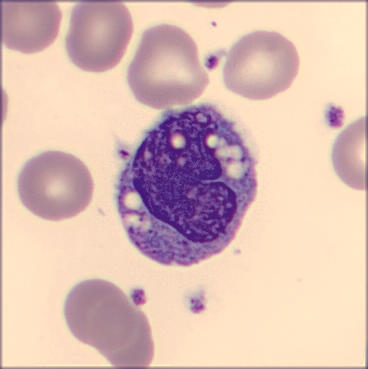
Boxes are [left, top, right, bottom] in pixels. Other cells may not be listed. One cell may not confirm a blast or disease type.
Blood smear, cell morphology.
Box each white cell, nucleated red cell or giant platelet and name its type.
Monocyte: [114, 103, 258, 268]